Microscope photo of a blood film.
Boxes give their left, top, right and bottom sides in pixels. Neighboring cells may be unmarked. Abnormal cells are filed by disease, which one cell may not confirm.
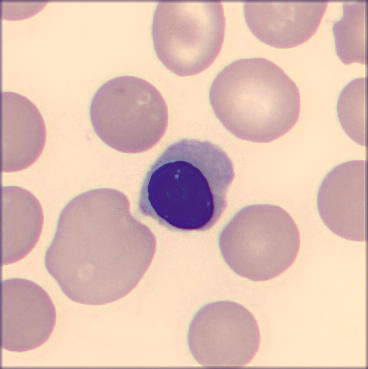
Erythroblast: left=139, top=137, right=234, bottom=232